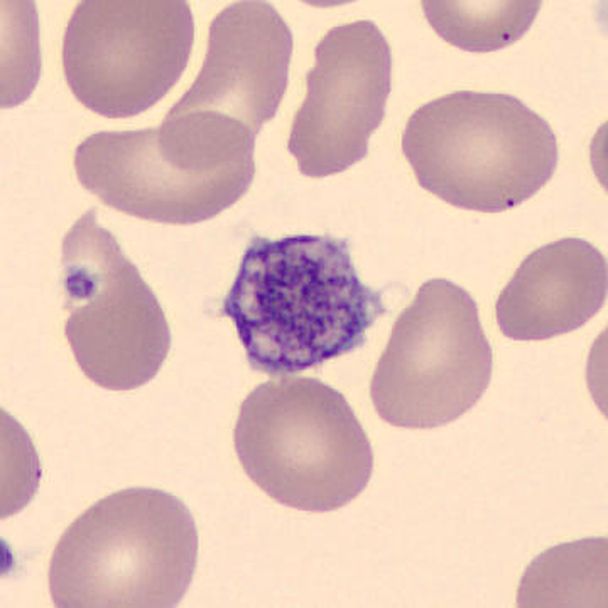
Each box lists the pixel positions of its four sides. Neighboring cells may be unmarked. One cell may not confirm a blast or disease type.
Stained blood film.
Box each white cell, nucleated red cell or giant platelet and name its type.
Giant platelet: left=220, top=226, right=379, bottom=375